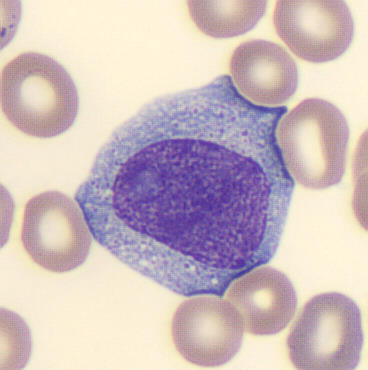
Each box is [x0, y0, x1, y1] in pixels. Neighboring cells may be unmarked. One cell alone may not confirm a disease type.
Stained blood film.
[78, 69, 296, 300]: monoblast